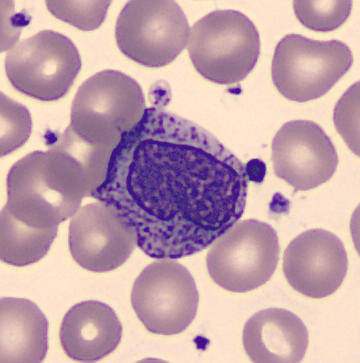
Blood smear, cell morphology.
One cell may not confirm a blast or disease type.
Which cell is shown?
The cell is a metamyelocyte.